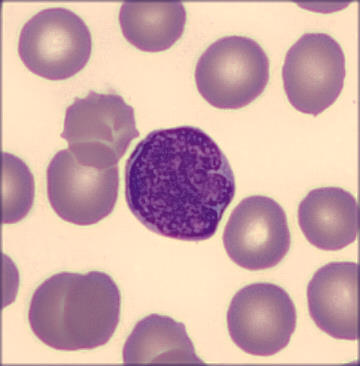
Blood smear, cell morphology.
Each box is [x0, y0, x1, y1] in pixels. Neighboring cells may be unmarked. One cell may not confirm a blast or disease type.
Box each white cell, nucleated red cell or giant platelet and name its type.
Follicular lymphoma cell: [123, 124, 237, 242]